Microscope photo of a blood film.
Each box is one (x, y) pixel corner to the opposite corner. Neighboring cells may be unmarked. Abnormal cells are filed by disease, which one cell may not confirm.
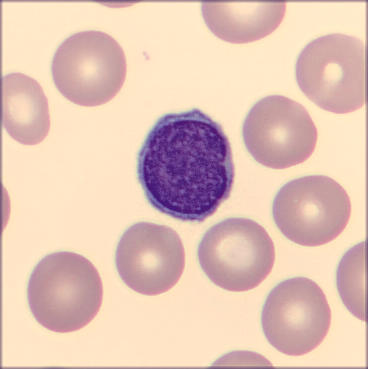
Lymphocyte: (135, 106) to (235, 221)